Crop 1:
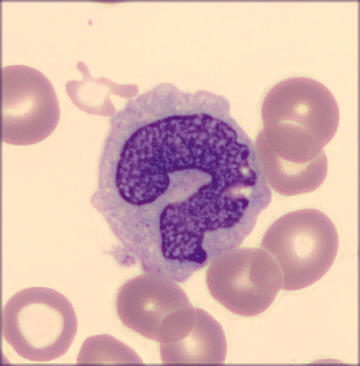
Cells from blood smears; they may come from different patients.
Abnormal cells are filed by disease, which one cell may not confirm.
Monocyte.
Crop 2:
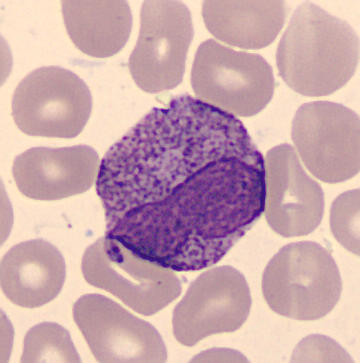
Metamyelocyte.
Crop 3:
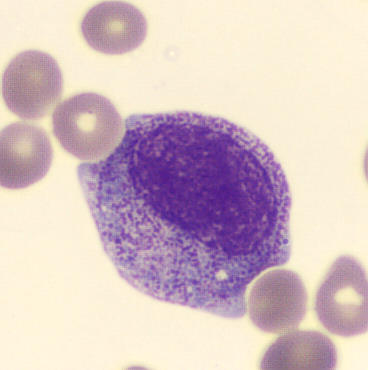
Promyelocyte.
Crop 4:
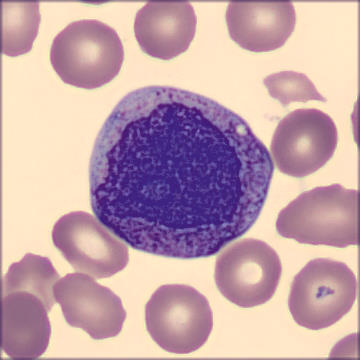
Acute promyelocytic leukemia (AML-M3) cell.